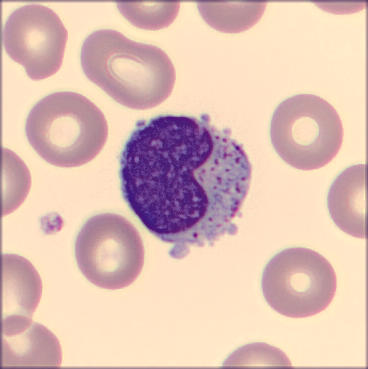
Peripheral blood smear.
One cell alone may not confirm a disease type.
This is a large granular lymphocyte.